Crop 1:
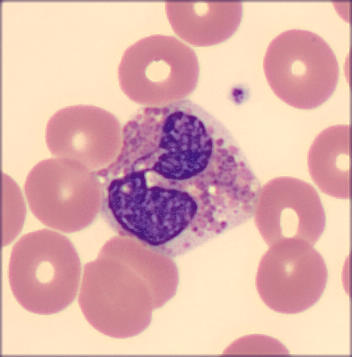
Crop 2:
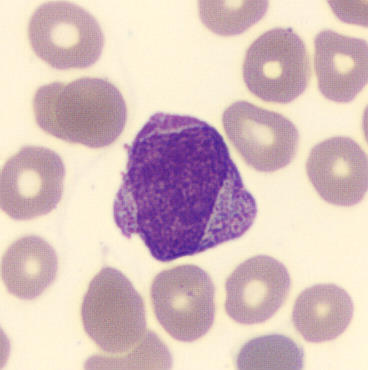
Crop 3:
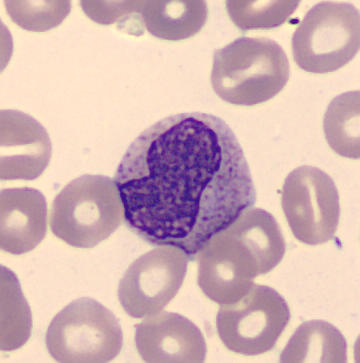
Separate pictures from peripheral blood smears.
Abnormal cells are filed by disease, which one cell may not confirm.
Crop 1: eosinophil
Crop 2: acute promyelocytic leukemia (AML-M3) cell
Crop 3: metamyelocyte